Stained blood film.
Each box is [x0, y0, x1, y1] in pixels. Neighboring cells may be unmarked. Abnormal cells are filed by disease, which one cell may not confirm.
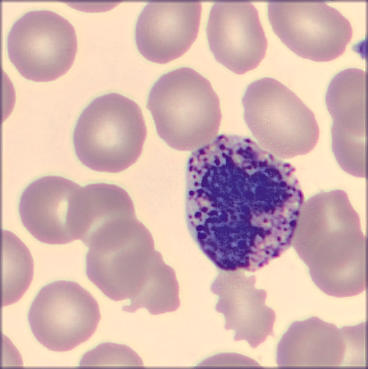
Basophil: [181, 132, 303, 273]